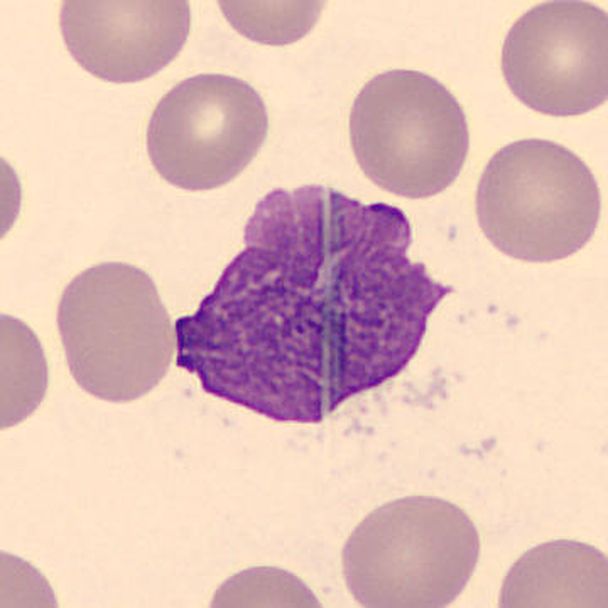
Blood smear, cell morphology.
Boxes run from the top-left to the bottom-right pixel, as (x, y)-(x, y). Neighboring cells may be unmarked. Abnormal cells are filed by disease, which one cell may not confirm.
(174, 182)-(447, 428): lysed cell